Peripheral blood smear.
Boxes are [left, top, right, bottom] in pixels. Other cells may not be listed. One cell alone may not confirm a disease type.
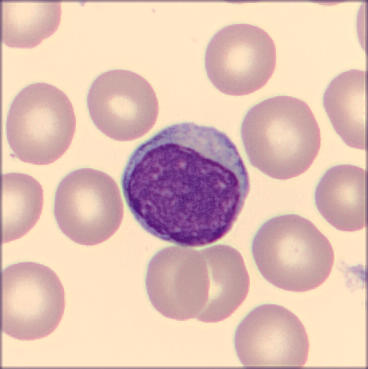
[121, 119, 251, 248]: lymphocyte